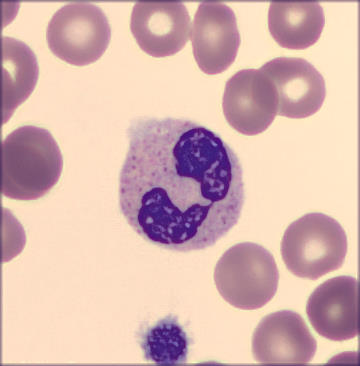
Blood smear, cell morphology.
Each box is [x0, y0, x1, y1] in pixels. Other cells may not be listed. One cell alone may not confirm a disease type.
Neutrophil: [117, 116, 246, 253]